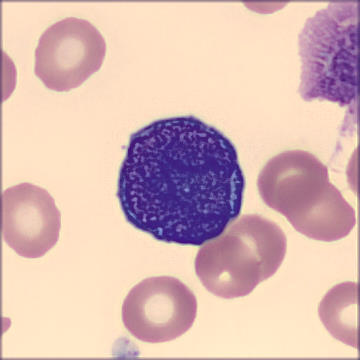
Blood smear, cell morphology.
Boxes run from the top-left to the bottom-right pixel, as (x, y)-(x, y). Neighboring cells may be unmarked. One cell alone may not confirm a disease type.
Acute promyelocytic leukemia (AML-M3) cell: (114, 114)-(247, 247)